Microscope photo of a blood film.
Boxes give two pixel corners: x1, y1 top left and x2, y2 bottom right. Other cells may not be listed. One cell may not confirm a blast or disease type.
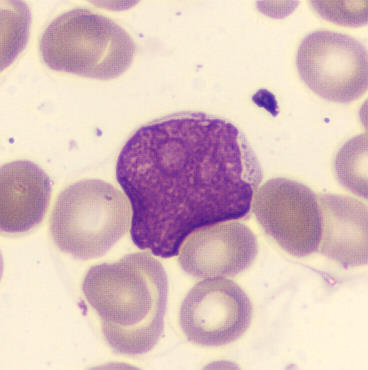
Lymphoblast: x1=114 y1=107 x2=261 y2=260